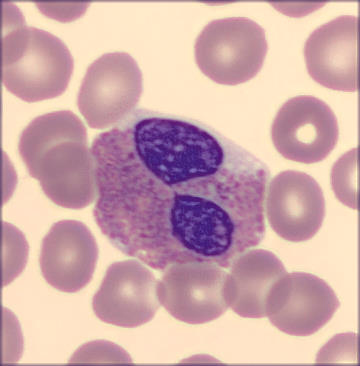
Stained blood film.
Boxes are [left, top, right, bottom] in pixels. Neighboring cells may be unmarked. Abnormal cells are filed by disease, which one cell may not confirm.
Eosinophil: [86, 106, 268, 274]